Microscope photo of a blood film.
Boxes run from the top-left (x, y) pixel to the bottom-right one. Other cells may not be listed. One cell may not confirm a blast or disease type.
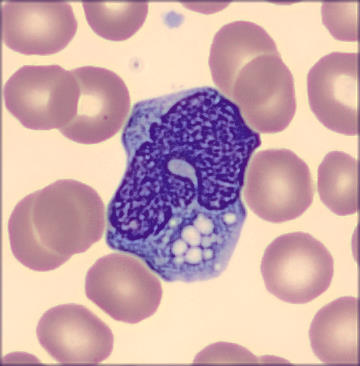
Monocyte: (104, 85) to (259, 286)